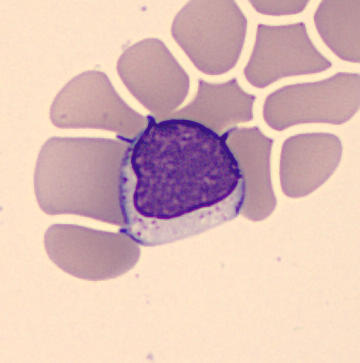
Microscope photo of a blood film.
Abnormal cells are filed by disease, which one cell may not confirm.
Large granular lymphocyte.